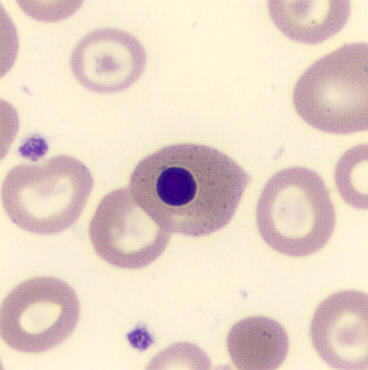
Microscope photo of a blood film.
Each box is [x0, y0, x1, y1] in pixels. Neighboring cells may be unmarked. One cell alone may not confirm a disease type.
[129, 141, 248, 238]: erythroblast